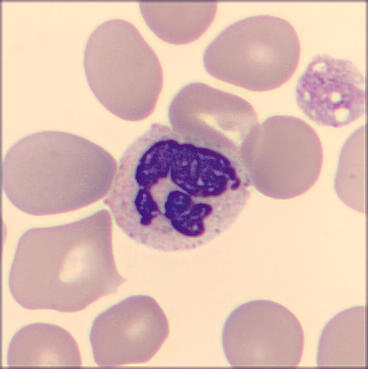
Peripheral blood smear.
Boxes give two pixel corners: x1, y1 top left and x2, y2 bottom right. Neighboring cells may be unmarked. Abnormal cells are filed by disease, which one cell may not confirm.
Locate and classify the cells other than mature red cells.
Neutrophil: x1=104 y1=121 x2=249 y2=254